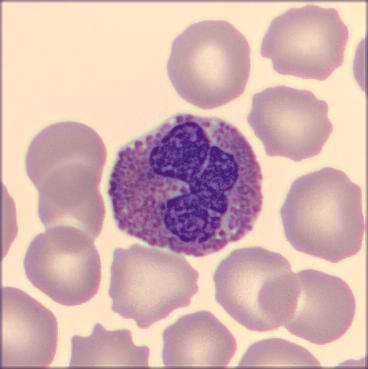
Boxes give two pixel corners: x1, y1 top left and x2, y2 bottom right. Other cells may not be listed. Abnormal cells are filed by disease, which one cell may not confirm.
Microscope photo of a blood film.
x1=106 y1=111 x2=263 y2=259: eosinophil